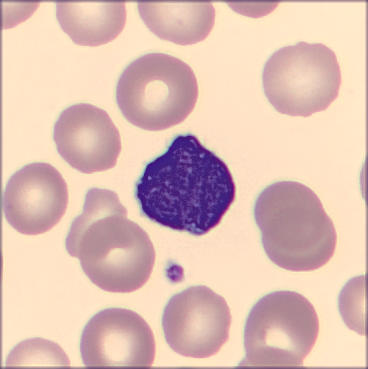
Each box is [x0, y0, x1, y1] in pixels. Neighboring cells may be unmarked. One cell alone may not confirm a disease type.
Stained blood film.
[133, 131, 236, 236]: follicular lymphoma cell